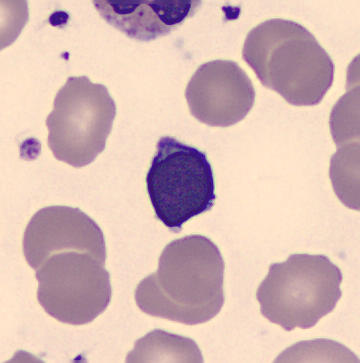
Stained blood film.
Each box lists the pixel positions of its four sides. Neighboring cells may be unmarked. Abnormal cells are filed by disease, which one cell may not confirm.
left=145, top=135, right=216, bottom=232: lymphocyte